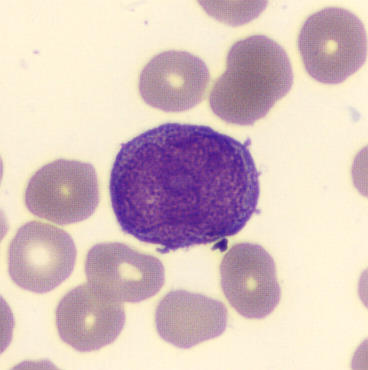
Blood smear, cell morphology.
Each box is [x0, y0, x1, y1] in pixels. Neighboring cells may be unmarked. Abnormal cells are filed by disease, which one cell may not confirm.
[106, 120, 262, 253]: acute promyelocytic leukemia (AML-M3) cell